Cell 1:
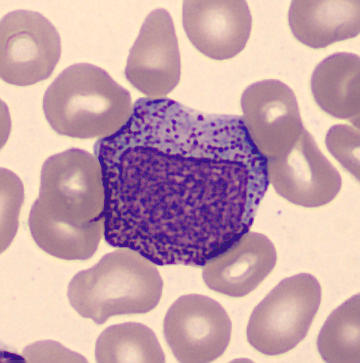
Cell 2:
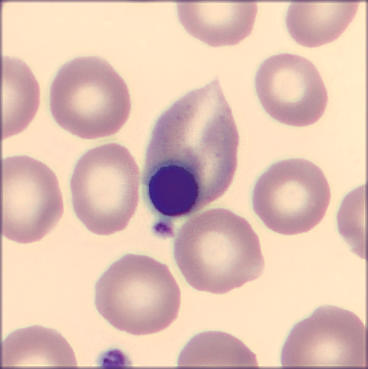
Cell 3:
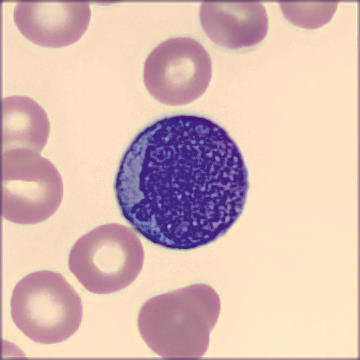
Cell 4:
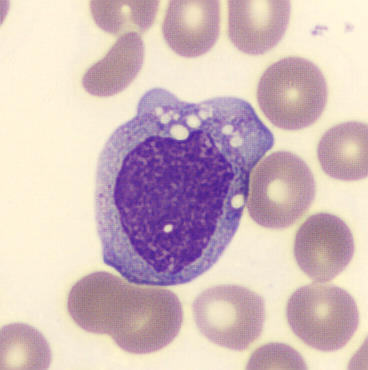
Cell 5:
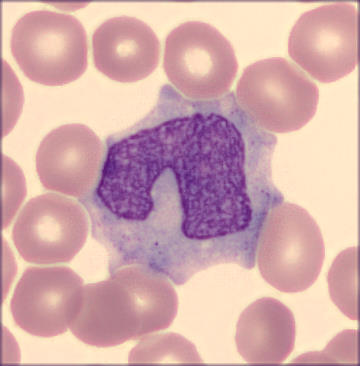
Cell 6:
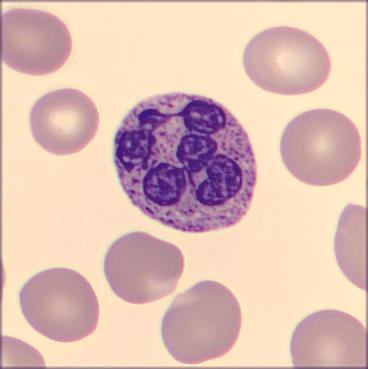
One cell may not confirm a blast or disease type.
Cells from blood smears; they may come from different patients.
Cell 1: promyelocyte
Cell 2: erythroblast
Cell 3: myeloblast
Cell 4: monocyte
Cell 5: monocyte
Cell 6: neutrophil